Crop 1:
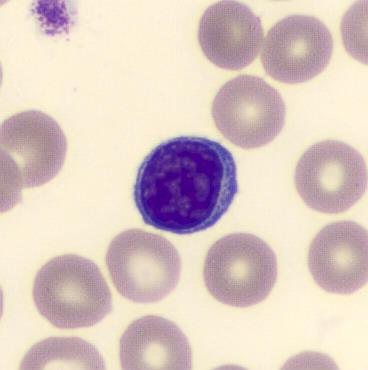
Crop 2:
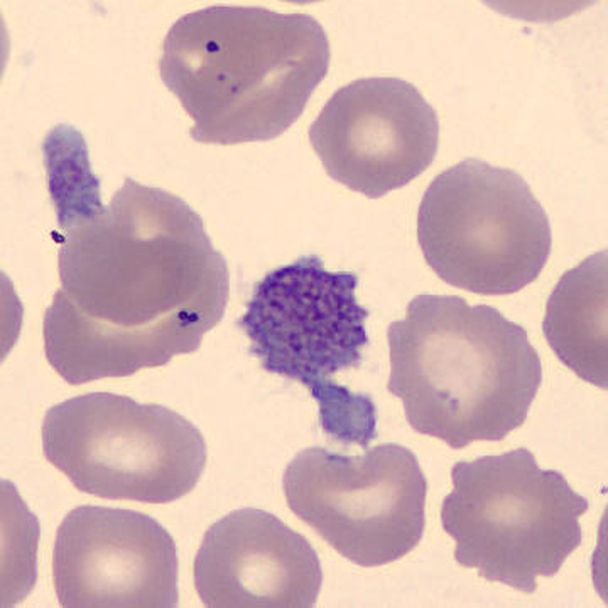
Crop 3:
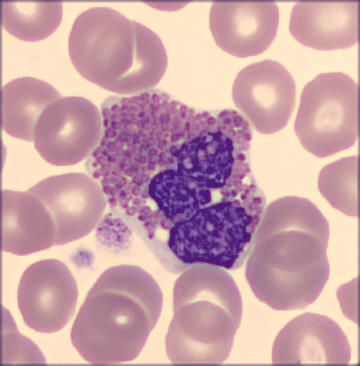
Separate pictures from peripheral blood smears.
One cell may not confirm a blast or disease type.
Crop 1: lymphocyte
Crop 2: giant platelet
Crop 3: eosinophil